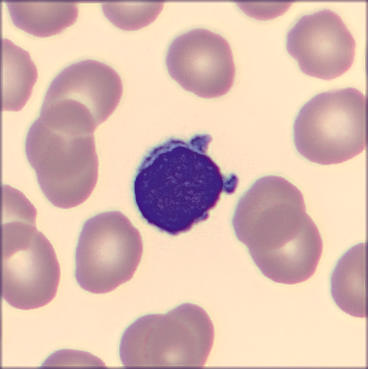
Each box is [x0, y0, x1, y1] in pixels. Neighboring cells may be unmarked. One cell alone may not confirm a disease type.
Blood smear, cell morphology.
Lymphocyte: [130, 132, 222, 235]